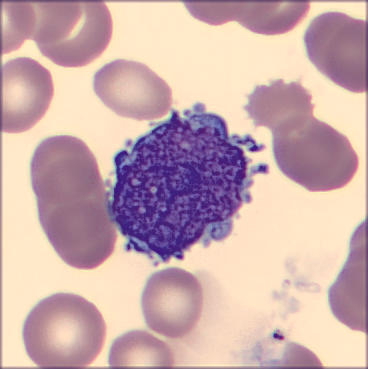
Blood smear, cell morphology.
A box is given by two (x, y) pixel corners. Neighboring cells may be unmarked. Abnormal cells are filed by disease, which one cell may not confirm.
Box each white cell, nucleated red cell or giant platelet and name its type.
Lymphoblast: (103, 104)-(255, 265)